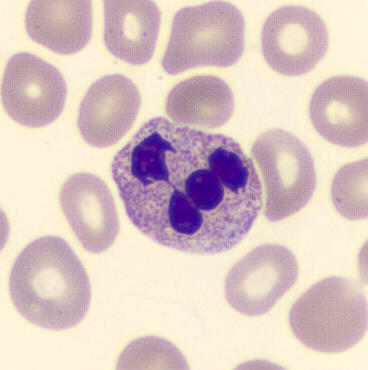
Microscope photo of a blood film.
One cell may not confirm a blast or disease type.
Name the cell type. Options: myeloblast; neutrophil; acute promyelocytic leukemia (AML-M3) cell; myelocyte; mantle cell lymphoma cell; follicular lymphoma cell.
Neutrophil.